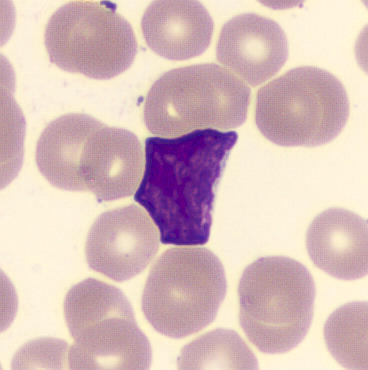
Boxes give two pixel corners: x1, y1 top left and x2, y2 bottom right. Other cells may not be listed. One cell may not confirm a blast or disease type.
Peripheral blood smear.
Follicular lymphoma cell: x1=134 y1=125 x2=239 y2=245